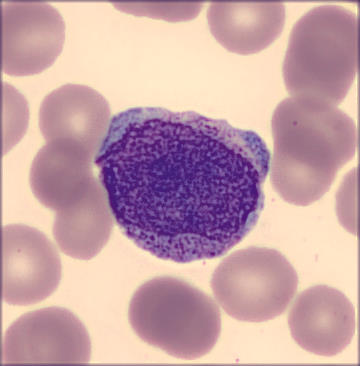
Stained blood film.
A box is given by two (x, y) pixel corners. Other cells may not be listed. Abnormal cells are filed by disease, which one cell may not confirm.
Acute promyelocytic leukemia (AML-M3) cell: (94, 104)-(270, 264)